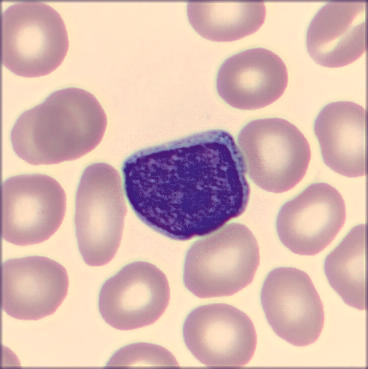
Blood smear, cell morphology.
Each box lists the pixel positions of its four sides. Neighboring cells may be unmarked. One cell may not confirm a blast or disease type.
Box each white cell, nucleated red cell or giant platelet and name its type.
Chronic lymphocytic leukemia cell: left=121, top=126, right=250, bottom=242